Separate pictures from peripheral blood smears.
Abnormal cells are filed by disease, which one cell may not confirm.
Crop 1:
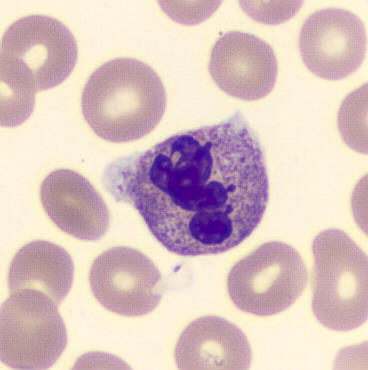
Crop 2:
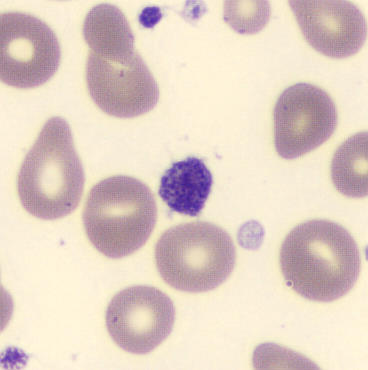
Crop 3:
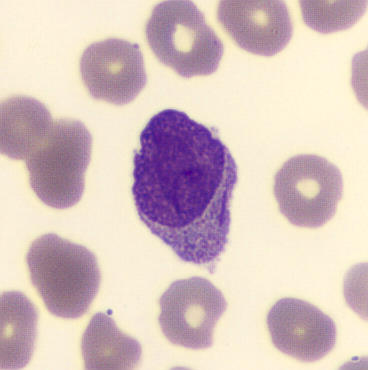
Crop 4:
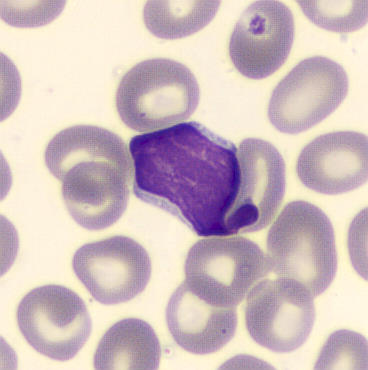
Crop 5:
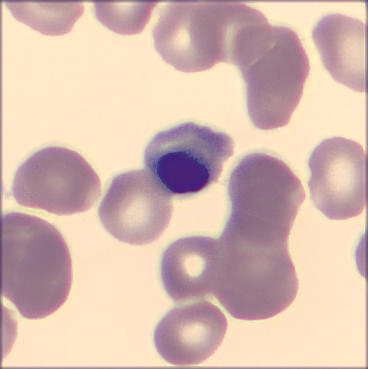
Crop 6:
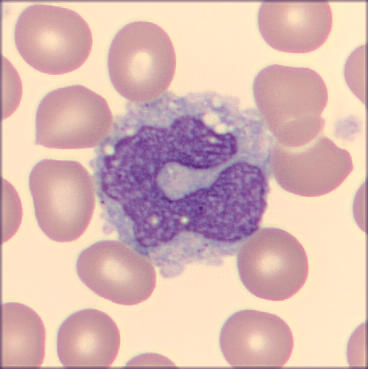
Crop 1: neutrophil
Crop 2: giant platelet
Crop 3: acute promyelocytic leukemia (AML-M3) cell
Crop 4: chronic lymphocytic leukemia cell
Crop 5: erythroblast
Crop 6: monocyte